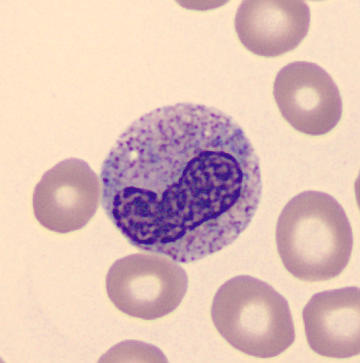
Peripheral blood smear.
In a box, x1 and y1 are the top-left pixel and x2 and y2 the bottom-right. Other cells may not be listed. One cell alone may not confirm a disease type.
x1=99 y1=100 x2=263 y2=265: metamyelocyte